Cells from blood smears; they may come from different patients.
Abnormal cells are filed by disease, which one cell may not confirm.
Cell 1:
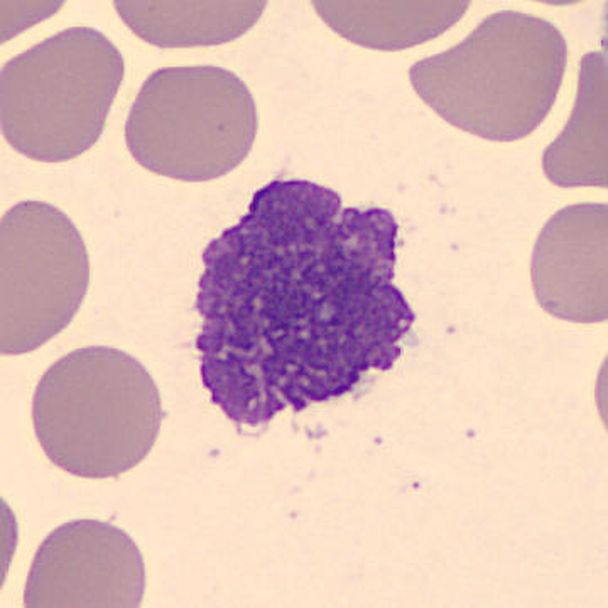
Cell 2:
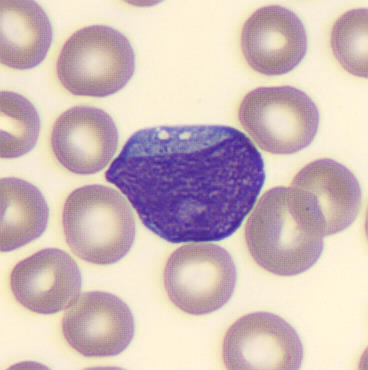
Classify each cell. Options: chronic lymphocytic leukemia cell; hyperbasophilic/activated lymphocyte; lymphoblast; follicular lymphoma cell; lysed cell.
Cell 1: lysed cell
Cell 2: lymphoblast